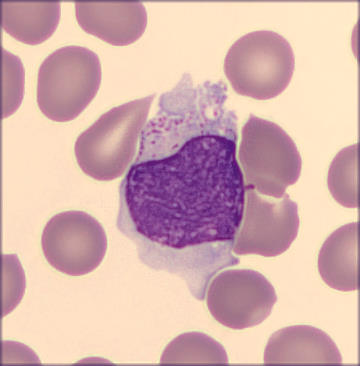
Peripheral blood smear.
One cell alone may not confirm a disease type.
The cell is a large granular lymphocyte.